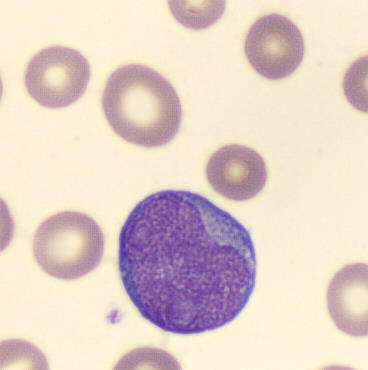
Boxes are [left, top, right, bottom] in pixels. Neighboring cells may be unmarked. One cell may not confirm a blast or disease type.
Blood smear, cell morphology.
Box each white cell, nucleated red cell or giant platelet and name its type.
Undifferentiated blast: [115, 187, 260, 336]